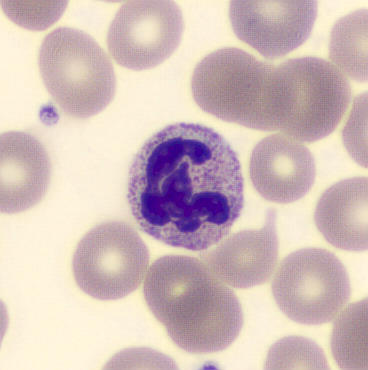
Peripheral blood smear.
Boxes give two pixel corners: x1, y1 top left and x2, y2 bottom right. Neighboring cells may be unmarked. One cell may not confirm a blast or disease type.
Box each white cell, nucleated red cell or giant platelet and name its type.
Neutrophil: x1=126 y1=119 x2=246 y2=252